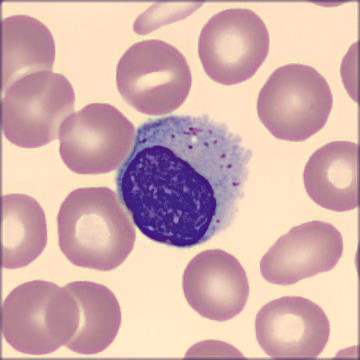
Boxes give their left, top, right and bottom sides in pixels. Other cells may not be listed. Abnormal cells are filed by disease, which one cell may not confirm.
Stained blood film.
left=116, top=112, right=249, bottom=251: large granular lymphocyte